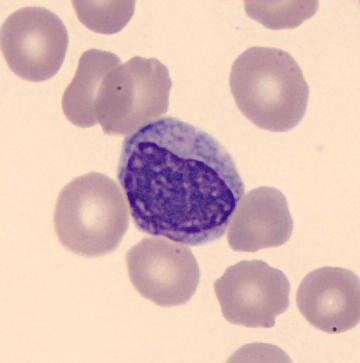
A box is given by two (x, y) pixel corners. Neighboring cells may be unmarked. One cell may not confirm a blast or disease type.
Blood smear, cell morphology.
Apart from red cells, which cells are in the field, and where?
Myelocyte: (117, 115)-(245, 246)